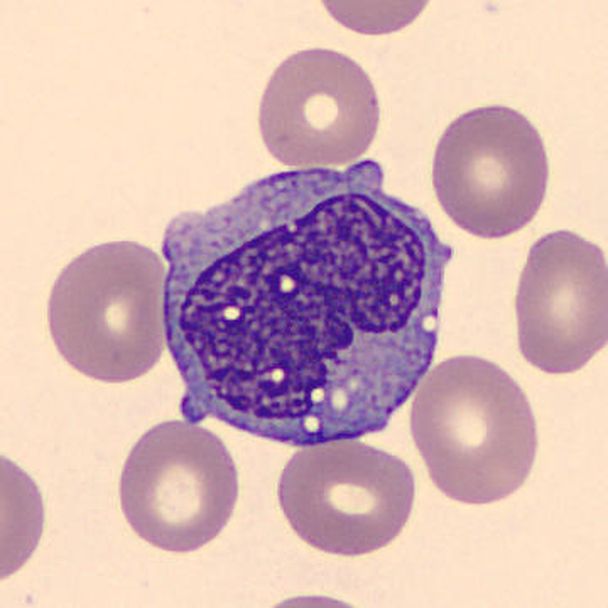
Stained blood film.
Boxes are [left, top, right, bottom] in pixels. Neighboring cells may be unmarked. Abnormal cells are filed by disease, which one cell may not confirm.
[159, 160, 455, 451]: monocyte